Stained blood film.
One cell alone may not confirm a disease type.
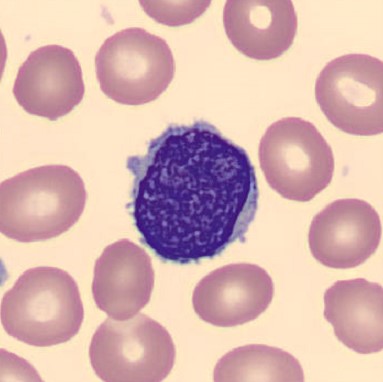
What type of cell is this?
This is a lymphocyte.